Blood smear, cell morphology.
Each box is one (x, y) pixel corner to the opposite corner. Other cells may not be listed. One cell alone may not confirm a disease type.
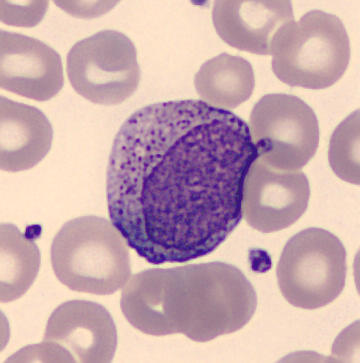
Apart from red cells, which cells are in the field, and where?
Myelocyte: (100, 100) to (253, 268)